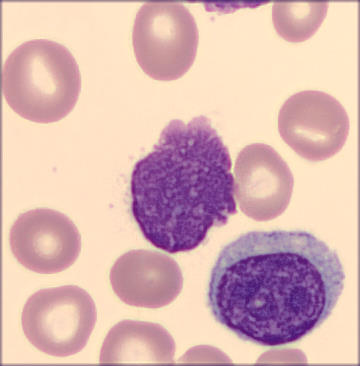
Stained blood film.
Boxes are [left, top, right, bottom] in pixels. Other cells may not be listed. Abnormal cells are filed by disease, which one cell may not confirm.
[125, 124, 234, 268]: lysed cell
[204, 226, 347, 347]: chronic lymphocytic leukemia cell